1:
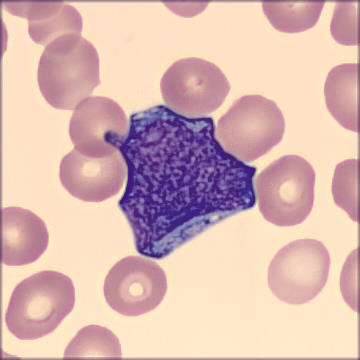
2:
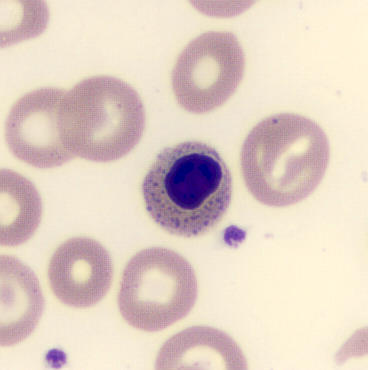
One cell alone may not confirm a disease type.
Stained blood films; one typed cell per picture, not always from one patient.
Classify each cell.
1: lymphoblast
2: erythroblast